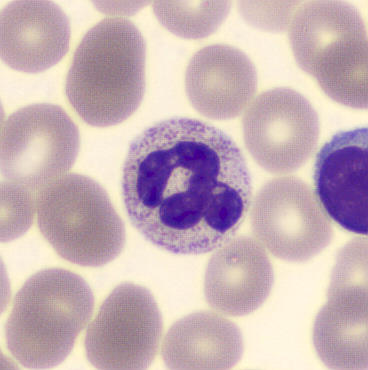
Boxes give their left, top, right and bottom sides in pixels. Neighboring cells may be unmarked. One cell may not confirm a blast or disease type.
Peripheral blood smear.
left=121, top=115, right=254, bottom=257: neutrophil